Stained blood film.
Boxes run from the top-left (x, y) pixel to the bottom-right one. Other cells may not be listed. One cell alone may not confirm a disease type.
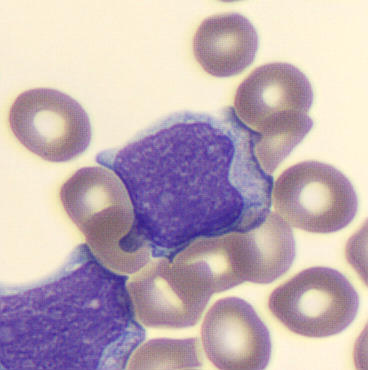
(7, 255) to (152, 370): undifferentiated blast
(95, 111) to (279, 251): undifferentiated blast